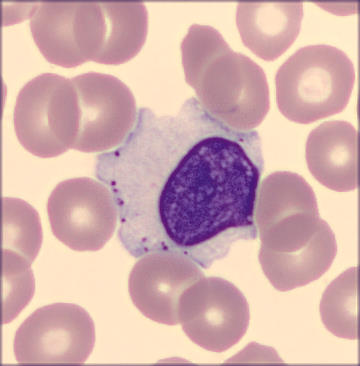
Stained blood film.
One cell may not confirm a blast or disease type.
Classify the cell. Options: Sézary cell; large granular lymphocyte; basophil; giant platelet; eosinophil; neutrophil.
Large granular lymphocyte.